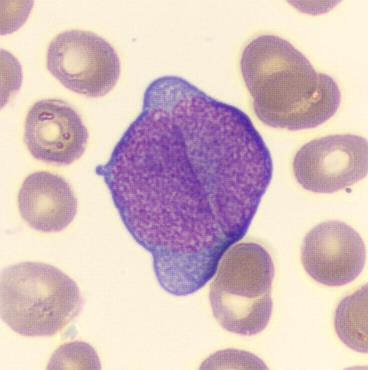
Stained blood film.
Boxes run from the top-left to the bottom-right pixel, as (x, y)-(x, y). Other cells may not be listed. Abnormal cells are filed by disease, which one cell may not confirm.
Acute promyelocytic leukemia (AML-M3) cell: (96, 68)-(275, 301)